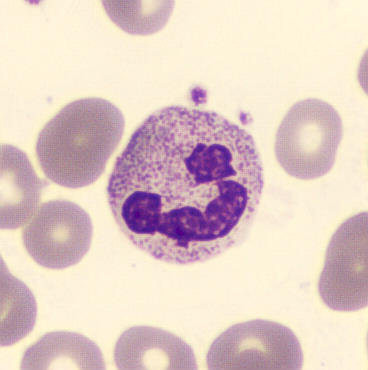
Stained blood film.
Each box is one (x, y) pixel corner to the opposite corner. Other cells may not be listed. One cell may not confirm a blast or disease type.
Neutrophil: (106, 104) to (266, 267)